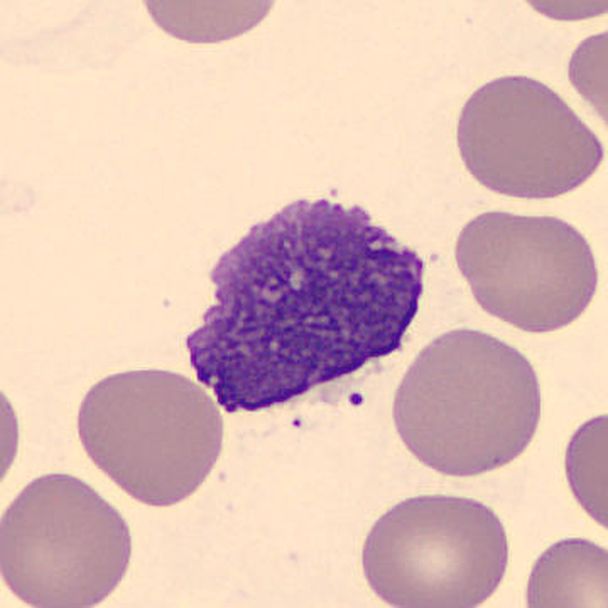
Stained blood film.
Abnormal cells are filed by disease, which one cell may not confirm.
This is a lysed cell.